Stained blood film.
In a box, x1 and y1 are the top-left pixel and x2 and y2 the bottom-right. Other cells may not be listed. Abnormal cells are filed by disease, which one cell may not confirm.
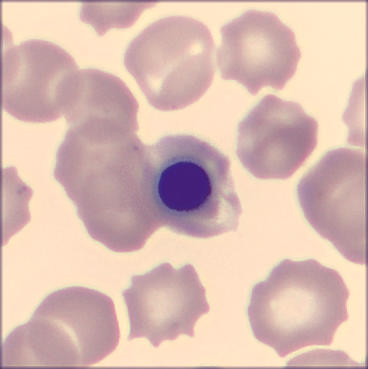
Erythroblast: x1=144 y1=134 x2=240 y2=239